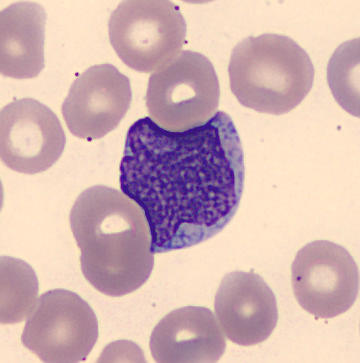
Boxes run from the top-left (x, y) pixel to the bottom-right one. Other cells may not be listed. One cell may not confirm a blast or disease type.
Stained blood film.
(118, 109) to (248, 253): undifferentiated blast